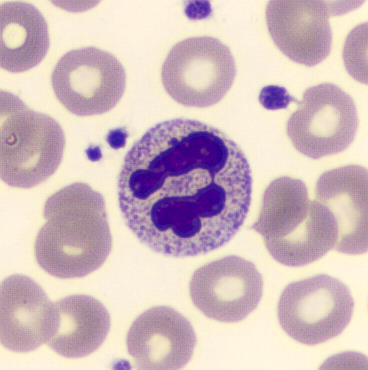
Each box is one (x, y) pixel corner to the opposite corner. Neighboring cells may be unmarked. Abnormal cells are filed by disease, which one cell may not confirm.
Peripheral blood smear.
Neutrophil: (114, 116) to (255, 261)